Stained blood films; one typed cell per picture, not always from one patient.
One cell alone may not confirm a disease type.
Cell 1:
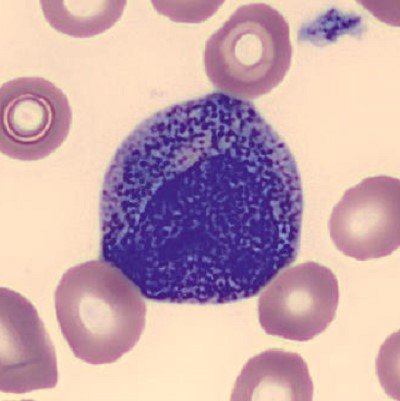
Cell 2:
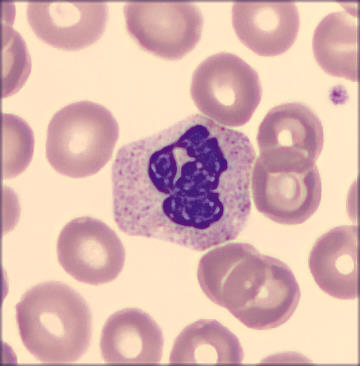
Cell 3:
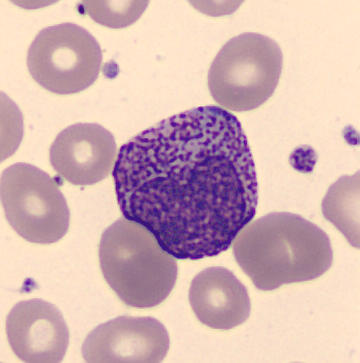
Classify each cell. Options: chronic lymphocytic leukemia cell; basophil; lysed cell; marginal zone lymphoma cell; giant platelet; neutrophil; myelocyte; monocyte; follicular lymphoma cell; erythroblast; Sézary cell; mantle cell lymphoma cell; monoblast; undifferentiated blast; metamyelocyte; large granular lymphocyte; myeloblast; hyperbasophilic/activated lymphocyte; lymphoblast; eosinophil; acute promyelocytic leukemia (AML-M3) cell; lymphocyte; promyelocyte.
Cell 1: promyelocyte
Cell 2: neutrophil
Cell 3: myelocyte